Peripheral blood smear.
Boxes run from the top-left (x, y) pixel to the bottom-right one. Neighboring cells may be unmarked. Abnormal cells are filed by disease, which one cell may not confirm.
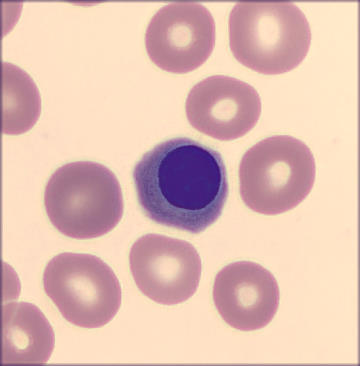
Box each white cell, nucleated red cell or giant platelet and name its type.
Erythroblast: (132, 135) to (228, 233)